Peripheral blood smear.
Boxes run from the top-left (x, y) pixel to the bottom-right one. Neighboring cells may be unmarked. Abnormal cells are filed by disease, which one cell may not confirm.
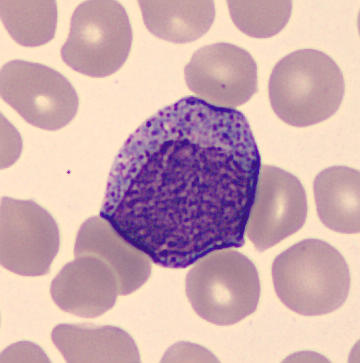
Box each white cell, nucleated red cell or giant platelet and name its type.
Promyelocyte: (100, 95) to (263, 270)